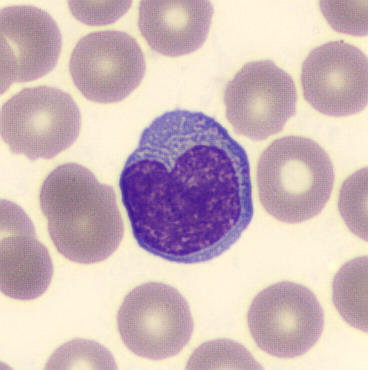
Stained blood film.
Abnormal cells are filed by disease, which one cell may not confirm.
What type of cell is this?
This is a hyperbasophilic/activated lymphocyte.